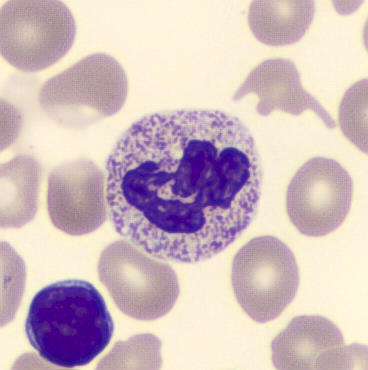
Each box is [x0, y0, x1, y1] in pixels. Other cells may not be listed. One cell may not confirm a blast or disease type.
Peripheral blood smear.
Lymphocyte: [14, 277, 108, 370]
Neutrophil: [103, 103, 263, 265]